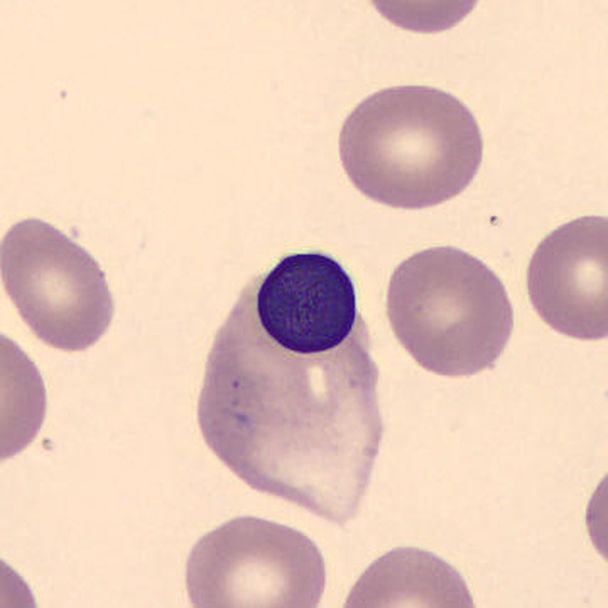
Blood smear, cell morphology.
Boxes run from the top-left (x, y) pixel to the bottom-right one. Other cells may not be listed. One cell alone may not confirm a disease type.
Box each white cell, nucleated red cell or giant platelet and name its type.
Erythroblast: (197, 253) to (385, 525)